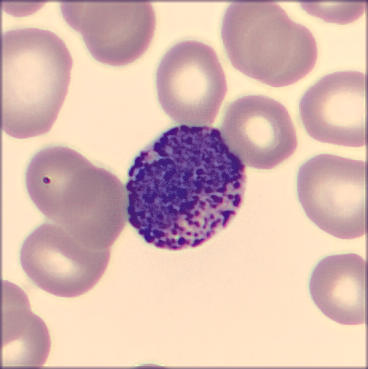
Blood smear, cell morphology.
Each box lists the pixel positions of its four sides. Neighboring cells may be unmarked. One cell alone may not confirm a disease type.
Basophil: left=123, top=122, right=247, bottom=252